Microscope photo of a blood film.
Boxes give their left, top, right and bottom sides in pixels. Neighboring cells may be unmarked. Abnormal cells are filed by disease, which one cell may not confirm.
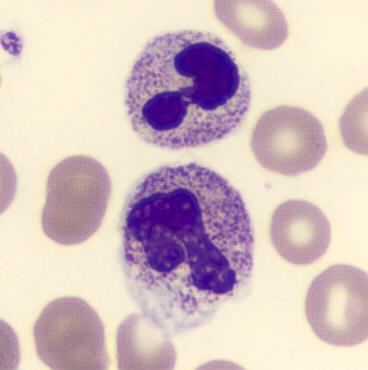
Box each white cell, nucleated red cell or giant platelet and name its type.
Neutrophil: left=114, top=159, right=259, bottom=335
Neutrophil: left=123, top=25, right=252, bottom=151